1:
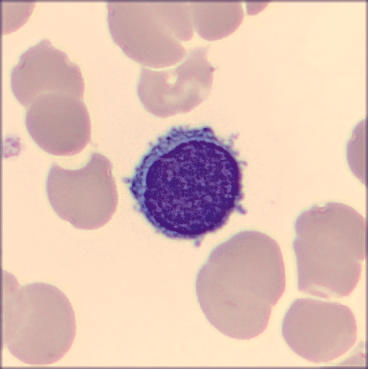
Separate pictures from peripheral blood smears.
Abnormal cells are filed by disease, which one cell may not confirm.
Marginal zone lymphoma cell.
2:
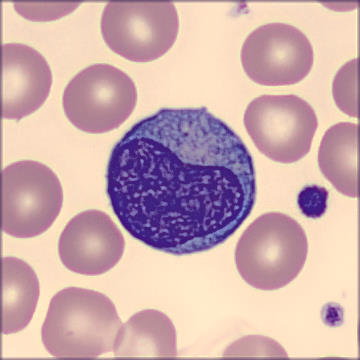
Hyperbasophilic/activated lymphocyte.
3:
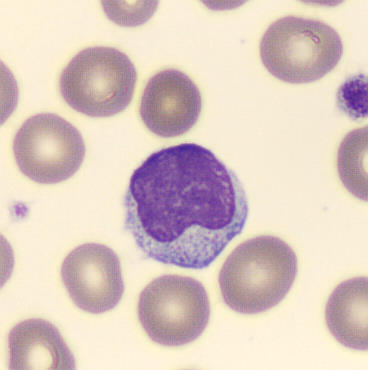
Large granular lymphocyte.